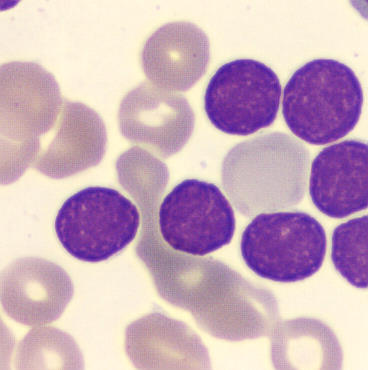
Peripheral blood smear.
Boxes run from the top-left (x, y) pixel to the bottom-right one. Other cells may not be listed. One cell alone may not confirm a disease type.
7 cells are marked: follicular lymphoma cell (7).
Follicular lymphoma cell: (52, 184) to (141, 263)
Follicular lymphoma cell: (144, 174) to (237, 268)
Follicular lymphoma cell: (186, 37) to (283, 151)
Follicular lymphoma cell: (238, 210) to (328, 283)
Follicular lymphoma cell: (281, 56) to (363, 144)
Follicular lymphoma cell: (308, 138) to (367, 218)
Follicular lymphoma cell: (329, 212) to (368, 290)